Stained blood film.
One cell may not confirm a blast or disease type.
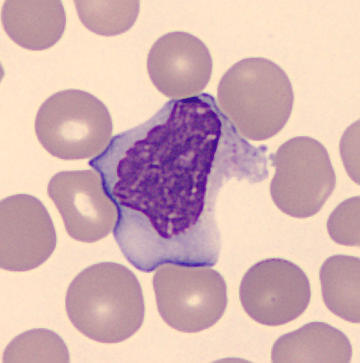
The cell is a hyperbasophilic/activated lymphocyte.